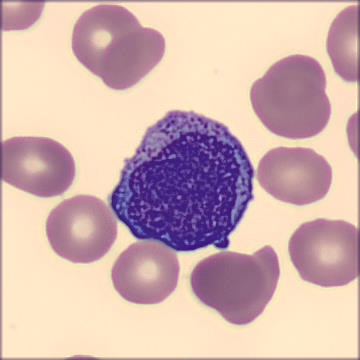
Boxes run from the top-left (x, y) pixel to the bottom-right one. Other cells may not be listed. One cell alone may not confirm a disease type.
Peripheral blood smear.
(108, 108) to (255, 254): acute promyelocytic leukemia (AML-M3) cell